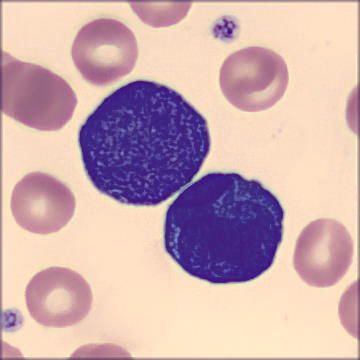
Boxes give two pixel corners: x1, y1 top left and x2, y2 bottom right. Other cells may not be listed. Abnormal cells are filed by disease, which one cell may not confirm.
Blood smear, cell morphology.
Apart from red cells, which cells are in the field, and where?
Acute promyelocytic leukemia (AML-M3) cell: x1=77 y1=77 x2=210 y2=207
Acute promyelocytic leukemia (AML-M3) cell: x1=162 y1=168 x2=286 y2=287